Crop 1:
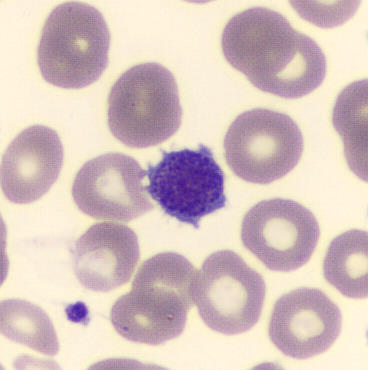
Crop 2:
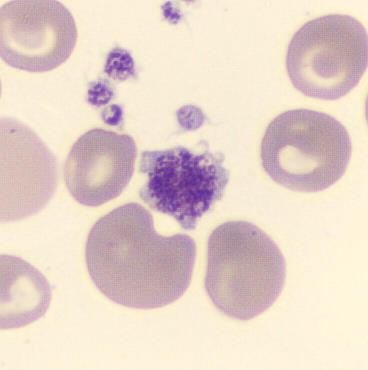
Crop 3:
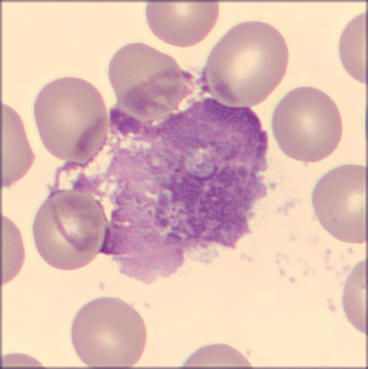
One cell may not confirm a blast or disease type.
Separate pictures from peripheral blood smears.
Crop 1: giant platelet
Crop 2: giant platelet
Crop 3: lysed cell